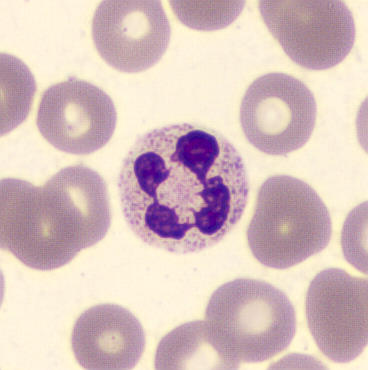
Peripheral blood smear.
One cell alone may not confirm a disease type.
This is a neutrophil.